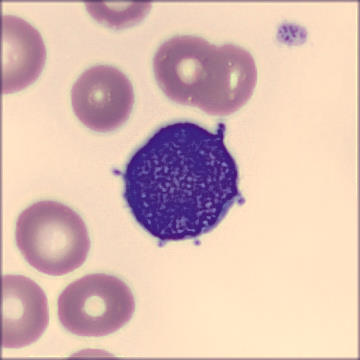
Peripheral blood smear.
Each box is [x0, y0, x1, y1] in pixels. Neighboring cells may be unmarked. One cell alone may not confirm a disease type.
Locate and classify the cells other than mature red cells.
Undifferentiated blast: [121, 118, 242, 244]